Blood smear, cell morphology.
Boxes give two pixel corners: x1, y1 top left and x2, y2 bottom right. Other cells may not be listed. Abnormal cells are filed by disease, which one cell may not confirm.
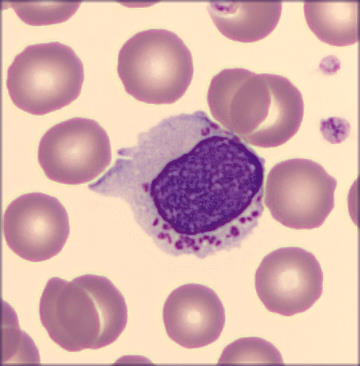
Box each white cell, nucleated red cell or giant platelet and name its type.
Large granular lymphocyte: x1=110 y1=112 x2=266 y2=260